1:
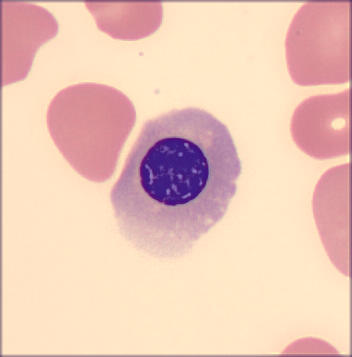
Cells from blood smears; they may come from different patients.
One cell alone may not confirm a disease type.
Erythroblast.
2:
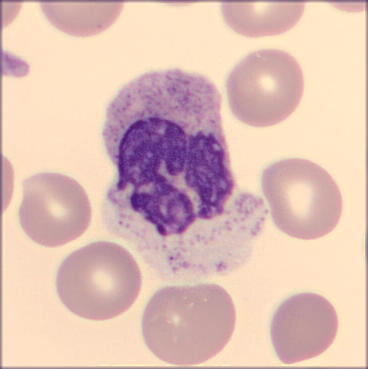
Neutrophil.